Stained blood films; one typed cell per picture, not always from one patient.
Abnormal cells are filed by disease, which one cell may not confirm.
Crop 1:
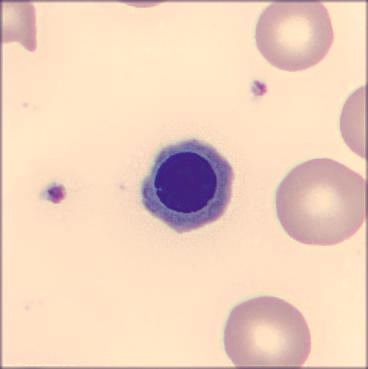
Erythroblast.
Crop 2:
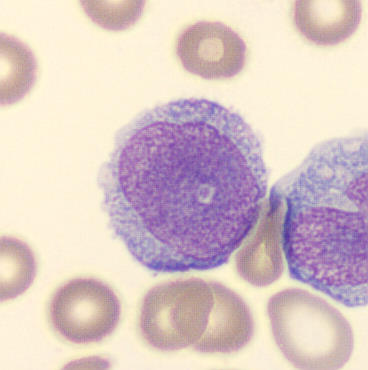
Monoblast.
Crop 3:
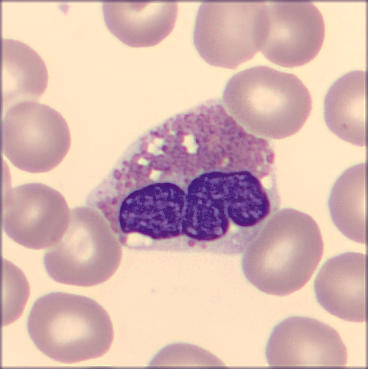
Eosinophil.
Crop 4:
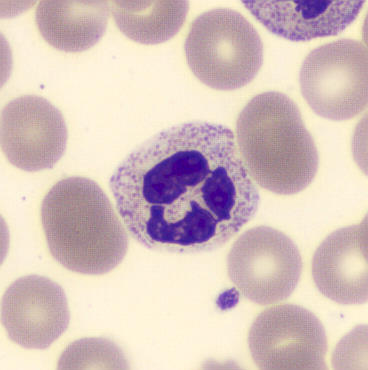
Neutrophil.
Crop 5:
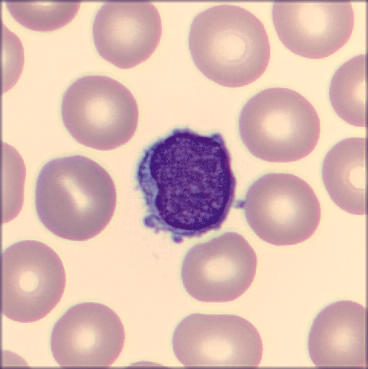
Lymphocyte.
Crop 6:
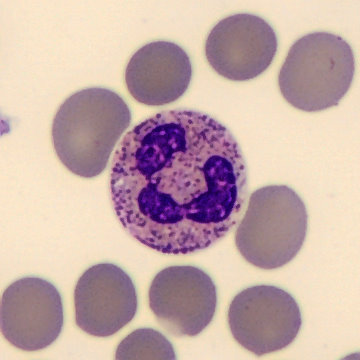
Neutrophil.